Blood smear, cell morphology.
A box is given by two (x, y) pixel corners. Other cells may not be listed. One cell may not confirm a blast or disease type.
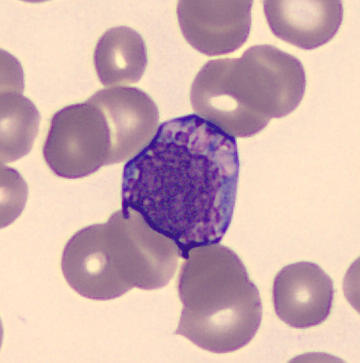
Lymphoblast: (121, 115)-(241, 258)